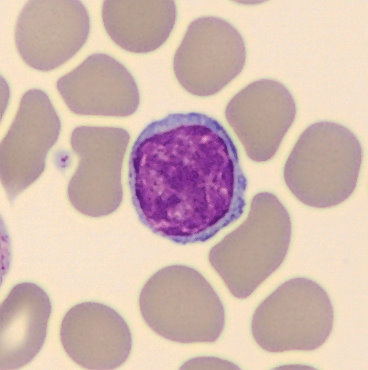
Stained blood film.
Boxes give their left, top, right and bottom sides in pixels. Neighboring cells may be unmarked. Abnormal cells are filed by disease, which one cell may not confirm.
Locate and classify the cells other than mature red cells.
Chronic lymphocytic leukemia cell: left=0, top=184, right=14, bottom=315
Chronic lymphocytic leukemia cell: left=126, top=107, right=248, bottom=247